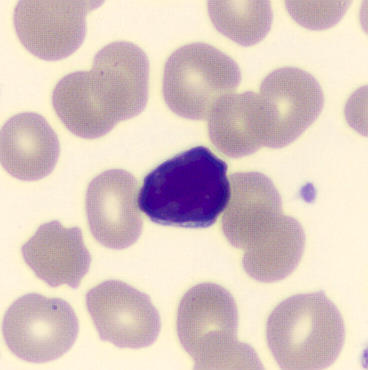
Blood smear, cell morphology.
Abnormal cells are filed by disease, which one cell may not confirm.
This is a chronic lymphocytic leukemia cell.